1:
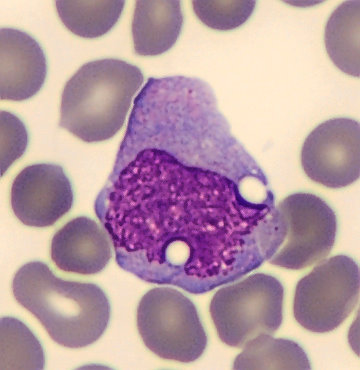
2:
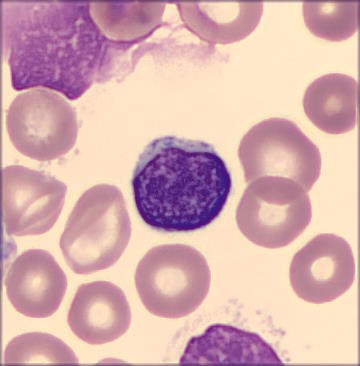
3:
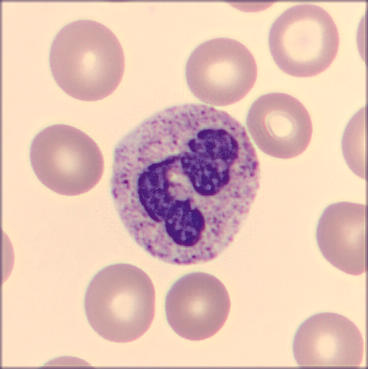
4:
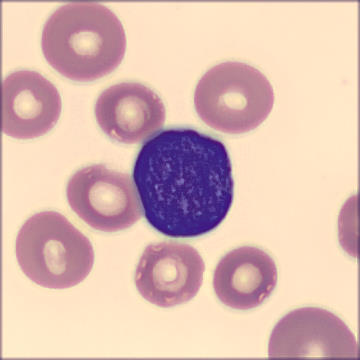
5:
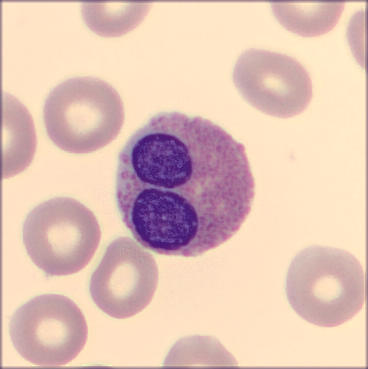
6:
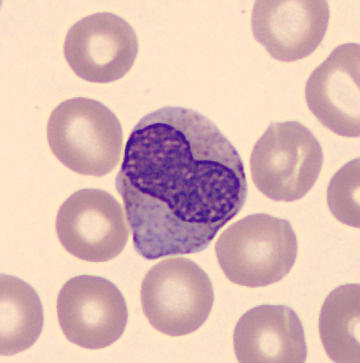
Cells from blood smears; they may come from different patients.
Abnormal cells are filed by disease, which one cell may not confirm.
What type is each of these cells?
1: monocyte
2: chronic lymphocytic leukemia cell
3: neutrophil
4: lymphoblast
5: eosinophil
6: metamyelocyte